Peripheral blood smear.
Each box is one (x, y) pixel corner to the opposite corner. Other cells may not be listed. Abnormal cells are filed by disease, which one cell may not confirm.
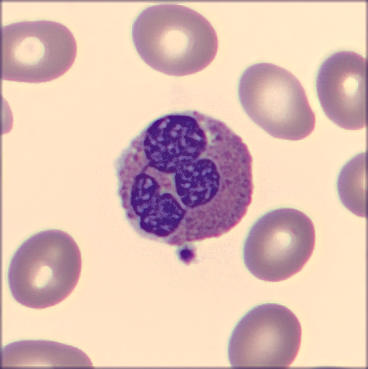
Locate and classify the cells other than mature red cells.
Eosinophil: (114, 107) to (254, 247)